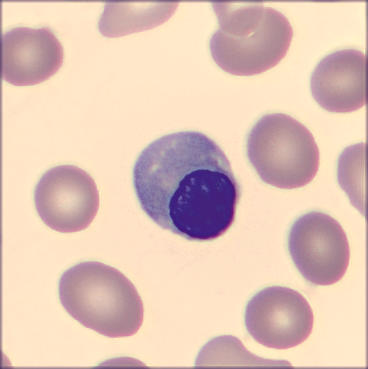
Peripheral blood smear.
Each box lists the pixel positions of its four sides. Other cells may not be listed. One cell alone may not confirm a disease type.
left=131, top=127, right=239, bottom=241: erythroblast